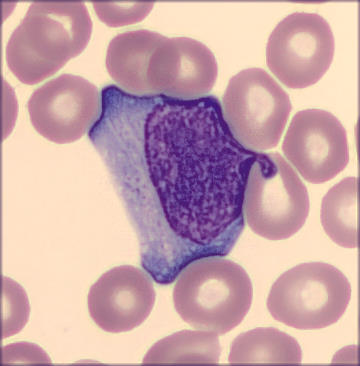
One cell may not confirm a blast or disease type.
Peripheral blood smear.
Hyperbasophilic/activated lymphocyte.